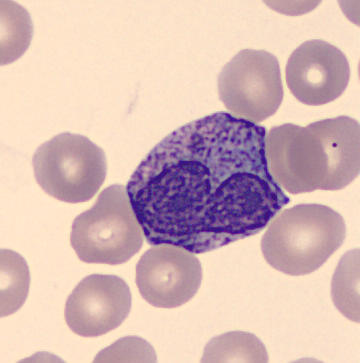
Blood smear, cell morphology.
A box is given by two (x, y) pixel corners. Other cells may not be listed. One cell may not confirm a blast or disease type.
Metamyelocyte: (124, 110)-(287, 256)